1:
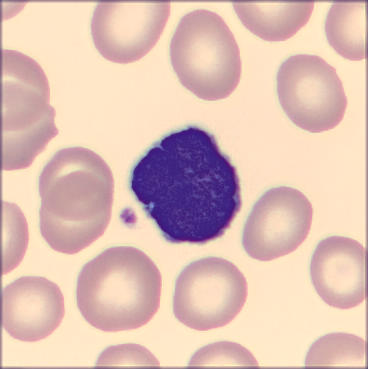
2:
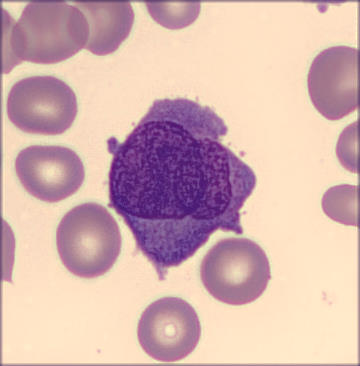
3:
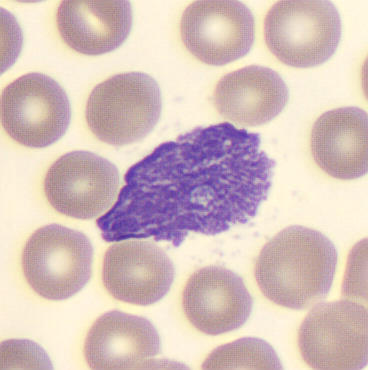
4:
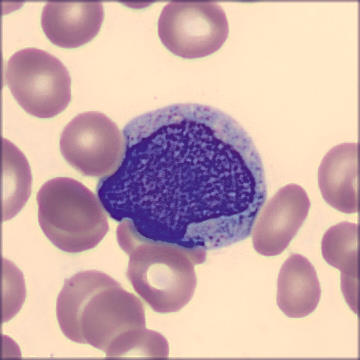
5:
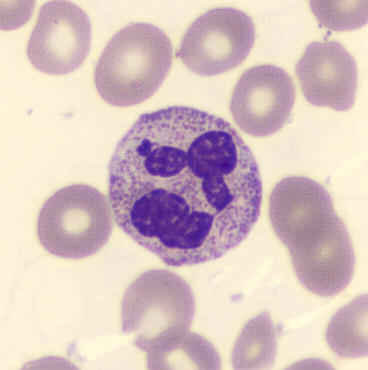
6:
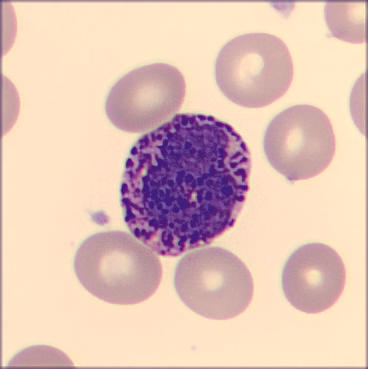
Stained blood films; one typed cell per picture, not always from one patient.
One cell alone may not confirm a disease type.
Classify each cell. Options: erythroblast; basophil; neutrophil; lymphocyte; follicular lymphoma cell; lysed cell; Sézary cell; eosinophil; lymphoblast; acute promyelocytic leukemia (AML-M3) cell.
1: Sézary cell
2: acute promyelocytic leukemia (AML-M3) cell
3: lysed cell
4: acute promyelocytic leukemia (AML-M3) cell
5: neutrophil
6: basophil